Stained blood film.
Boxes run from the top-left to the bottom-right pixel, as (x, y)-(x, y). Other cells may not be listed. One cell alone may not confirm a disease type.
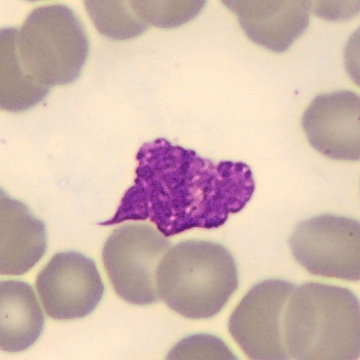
(106, 134)-(258, 239): lysed cell